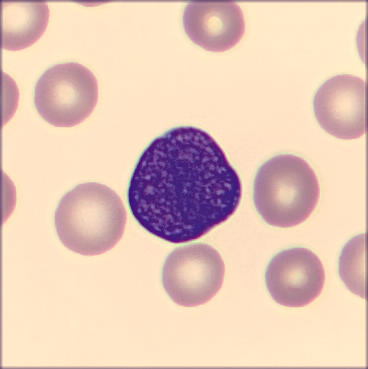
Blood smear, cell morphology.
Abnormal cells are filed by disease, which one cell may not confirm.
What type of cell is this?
The cell is a lymphoblast.